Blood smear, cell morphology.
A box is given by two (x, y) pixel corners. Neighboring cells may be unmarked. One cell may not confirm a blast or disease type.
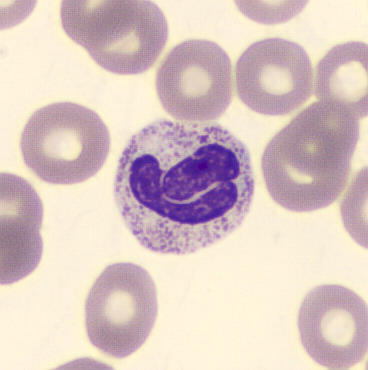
Neutrophil: (111, 117)-(257, 258)